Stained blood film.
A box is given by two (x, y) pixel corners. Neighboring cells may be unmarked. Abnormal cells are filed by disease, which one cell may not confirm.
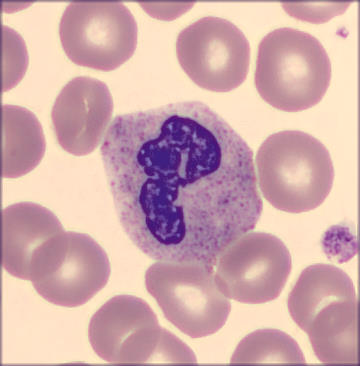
Neutrophil: (100, 99)-(261, 269)